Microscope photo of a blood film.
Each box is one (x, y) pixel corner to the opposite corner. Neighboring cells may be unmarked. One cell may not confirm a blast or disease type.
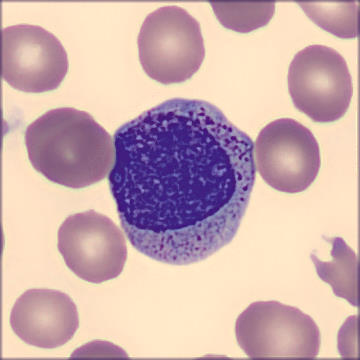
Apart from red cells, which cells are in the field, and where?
Acute promyelocytic leukemia (AML-M3) cell: (106, 97) to (258, 267)